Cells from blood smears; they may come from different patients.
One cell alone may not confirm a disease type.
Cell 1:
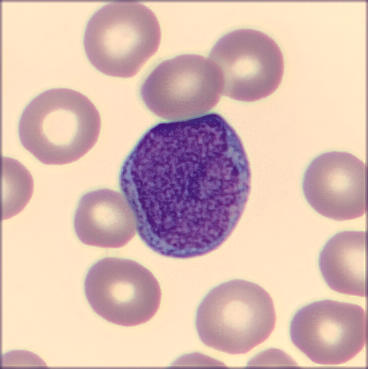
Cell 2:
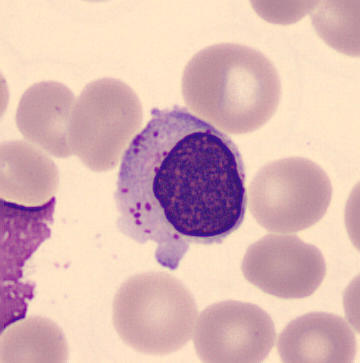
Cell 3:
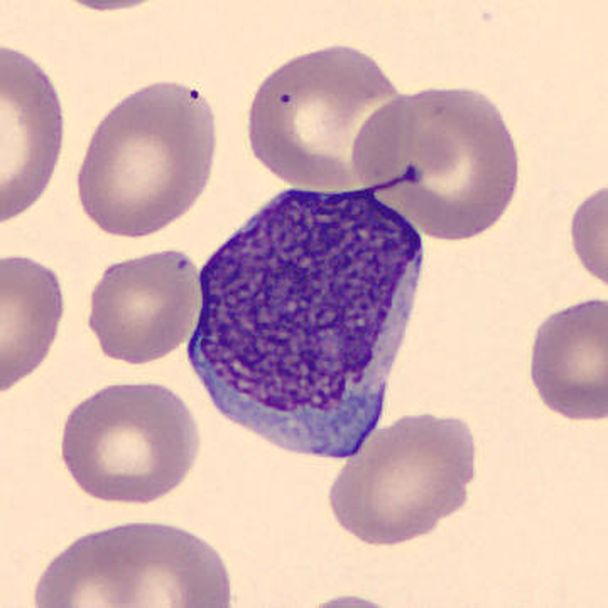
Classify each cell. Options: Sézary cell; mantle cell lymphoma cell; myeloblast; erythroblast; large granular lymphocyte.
Cell 1: myeloblast
Cell 2: large granular lymphocyte
Cell 3: myeloblast